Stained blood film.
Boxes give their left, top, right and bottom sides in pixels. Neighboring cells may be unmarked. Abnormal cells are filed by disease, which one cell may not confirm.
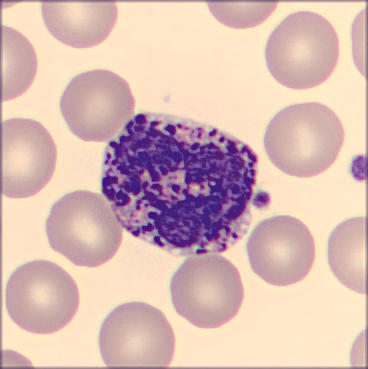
left=99, top=107, right=259, bottom=260: basophil